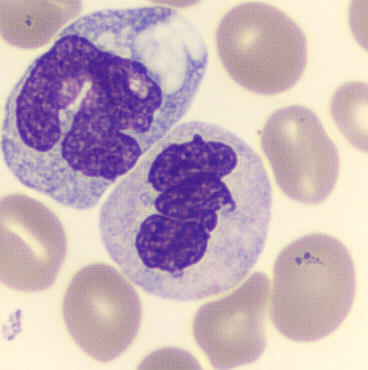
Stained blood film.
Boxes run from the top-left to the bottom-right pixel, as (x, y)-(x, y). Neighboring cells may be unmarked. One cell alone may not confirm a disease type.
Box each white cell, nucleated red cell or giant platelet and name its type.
Monocyte: (4, 5)-(205, 215)
Neutrophil: (96, 119)-(275, 302)